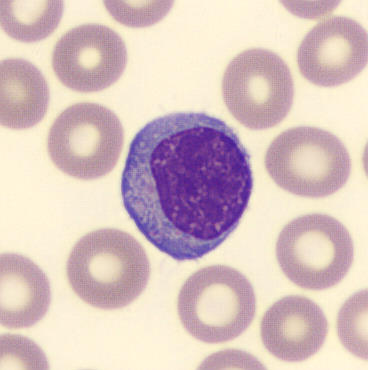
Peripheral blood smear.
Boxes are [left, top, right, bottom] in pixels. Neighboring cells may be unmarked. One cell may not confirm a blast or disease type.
Hyperbasophilic/activated lymphocyte: [118, 108, 257, 262]